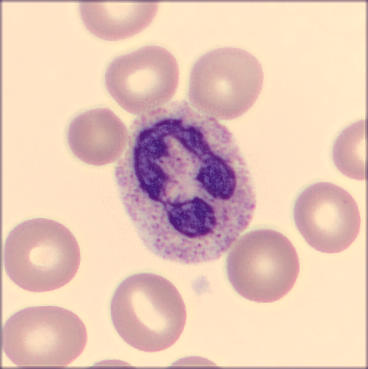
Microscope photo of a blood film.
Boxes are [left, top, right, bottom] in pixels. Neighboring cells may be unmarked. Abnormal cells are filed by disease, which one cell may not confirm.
Neutrophil: [114, 100, 256, 265]